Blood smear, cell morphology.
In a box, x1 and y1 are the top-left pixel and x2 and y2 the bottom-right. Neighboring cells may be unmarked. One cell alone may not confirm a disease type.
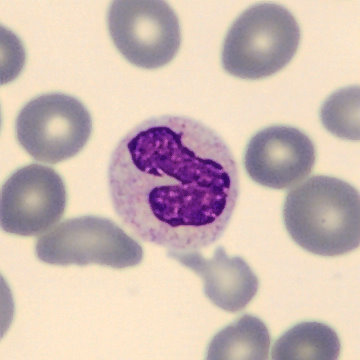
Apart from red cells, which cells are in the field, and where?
Neutrophil: x1=105 y1=113 x2=241 y2=252